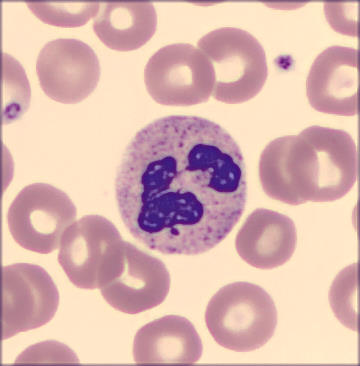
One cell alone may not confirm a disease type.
Stained blood film.
Classified as a neutrophil.